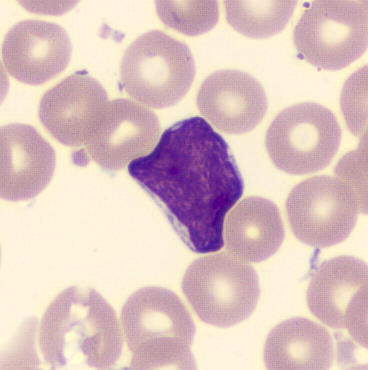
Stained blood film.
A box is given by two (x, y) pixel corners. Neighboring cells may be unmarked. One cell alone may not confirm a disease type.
Follicular lymphoma cell: (128, 115)-(246, 254)